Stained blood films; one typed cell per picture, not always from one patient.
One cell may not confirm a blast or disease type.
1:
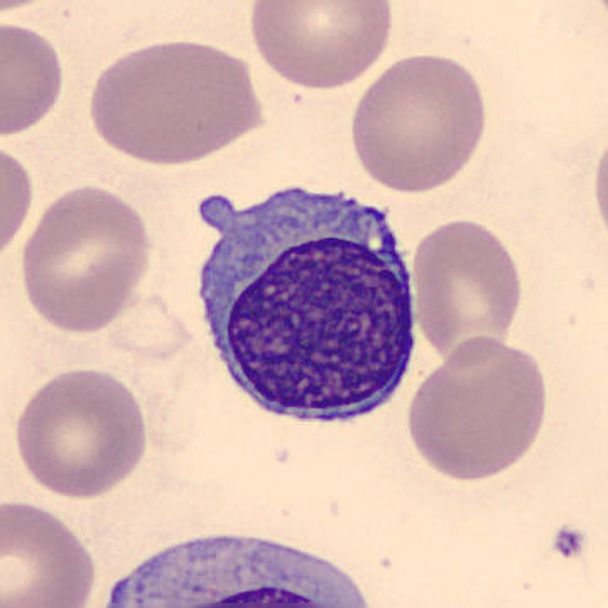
Marginal zone lymphoma cell.
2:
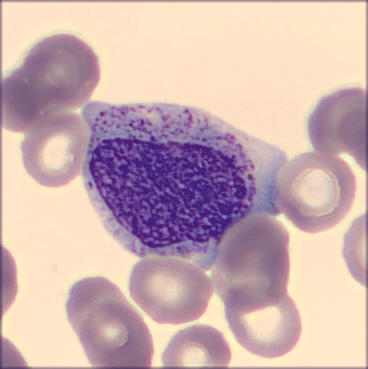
Myelocyte.